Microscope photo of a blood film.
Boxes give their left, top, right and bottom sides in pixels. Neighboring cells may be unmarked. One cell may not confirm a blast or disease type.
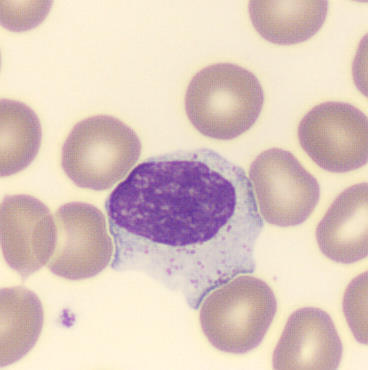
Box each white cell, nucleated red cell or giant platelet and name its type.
Large granular lymphocyte: left=101, top=144, right=263, bottom=311